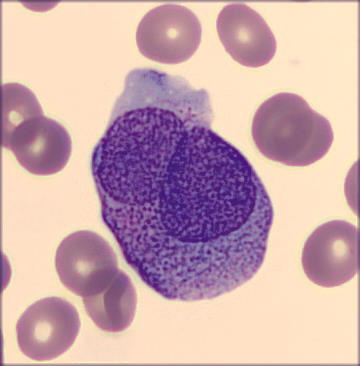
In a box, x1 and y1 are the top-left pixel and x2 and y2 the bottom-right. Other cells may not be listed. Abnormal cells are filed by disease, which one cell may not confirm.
Stained blood film.
Myeloblast: x1=90 y1=64 x2=274 y2=308